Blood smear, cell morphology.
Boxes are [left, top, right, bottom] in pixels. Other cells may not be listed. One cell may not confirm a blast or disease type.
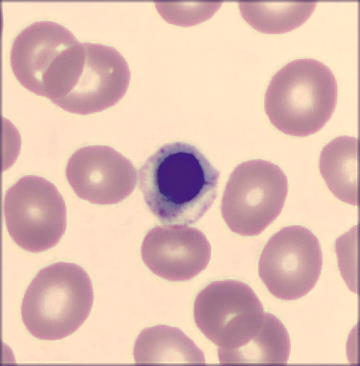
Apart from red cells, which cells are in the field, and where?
Erythroblast: [136, 140, 221, 223]